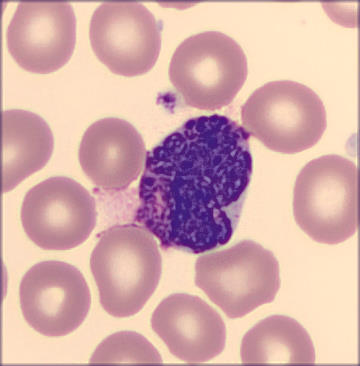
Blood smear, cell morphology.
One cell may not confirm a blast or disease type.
Basophil.